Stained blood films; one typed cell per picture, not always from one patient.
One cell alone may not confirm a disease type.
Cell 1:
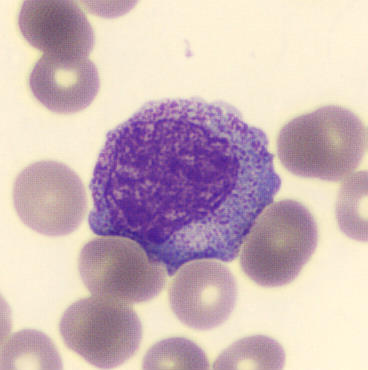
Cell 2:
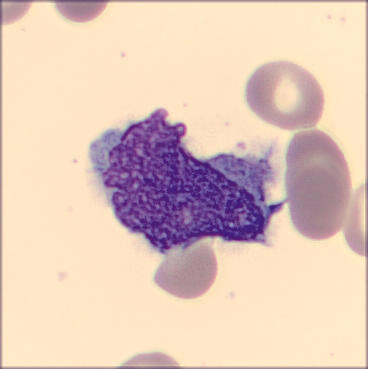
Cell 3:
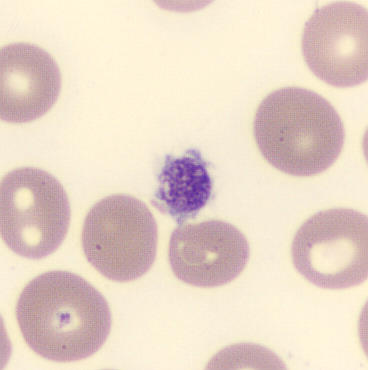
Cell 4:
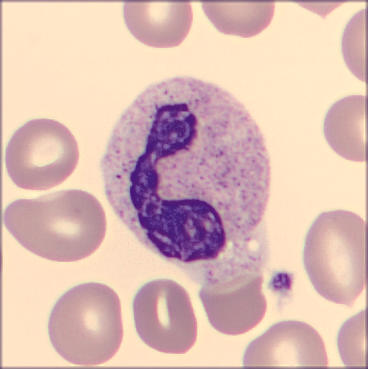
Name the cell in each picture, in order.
Cell 1: promyelocyte
Cell 2: acute promyelocytic leukemia (AML-M3) cell
Cell 3: giant platelet
Cell 4: neutrophil